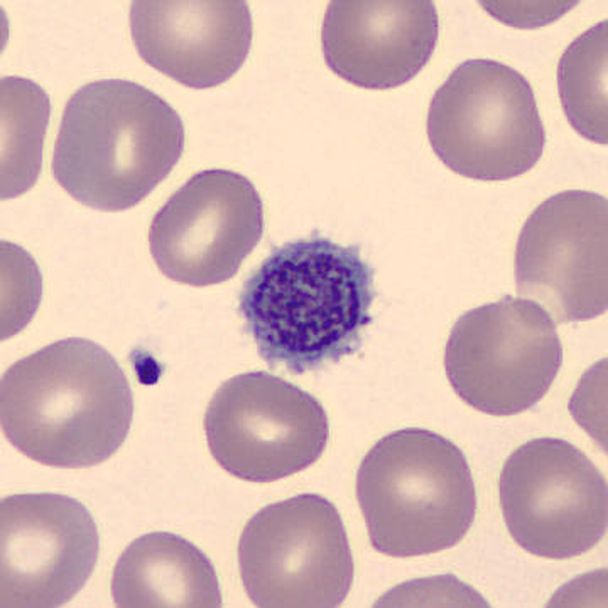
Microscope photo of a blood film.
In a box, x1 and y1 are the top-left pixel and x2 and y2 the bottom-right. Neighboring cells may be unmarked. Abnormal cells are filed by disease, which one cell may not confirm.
Giant platelet: x1=237 y1=234 x2=380 y2=375